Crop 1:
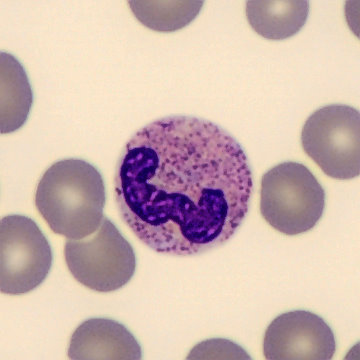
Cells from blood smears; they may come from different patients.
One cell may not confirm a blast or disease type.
Neutrophil.
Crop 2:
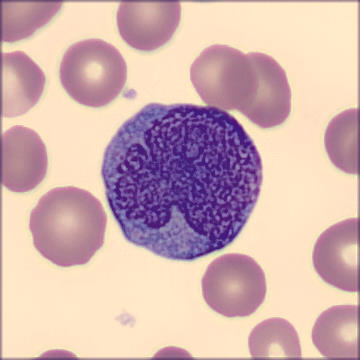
Acute promyelocytic leukemia (AML-M3) cell.
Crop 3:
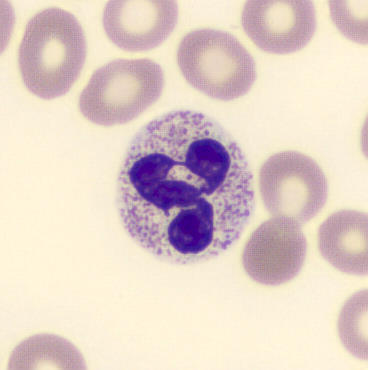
Neutrophil.
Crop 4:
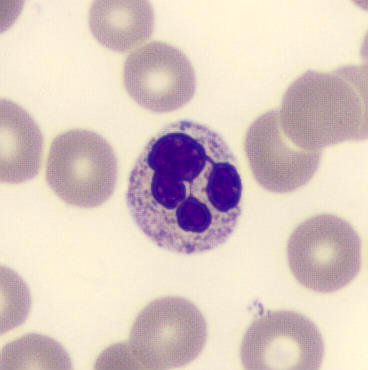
Neutrophil.